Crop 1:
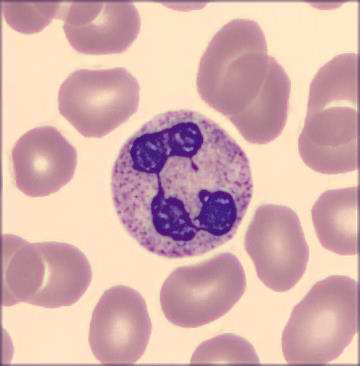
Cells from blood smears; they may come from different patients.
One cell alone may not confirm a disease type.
Neutrophil.
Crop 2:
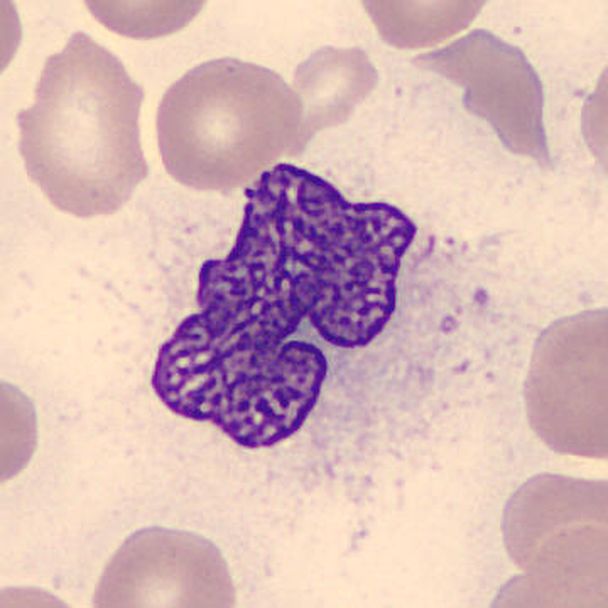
Lysed cell.